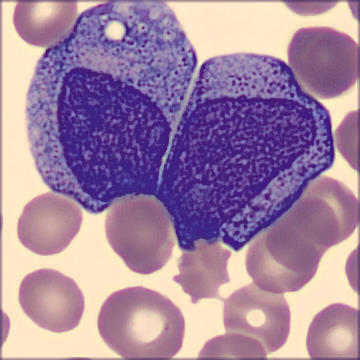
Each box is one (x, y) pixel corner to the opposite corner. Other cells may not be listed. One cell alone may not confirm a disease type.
Peripheral blood smear.
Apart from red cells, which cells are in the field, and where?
Acute promyelocytic leukemia (AML-M3) cell: (25, 5) to (199, 213)
Acute promyelocytic leukemia (AML-M3) cell: (160, 52) to (332, 250)